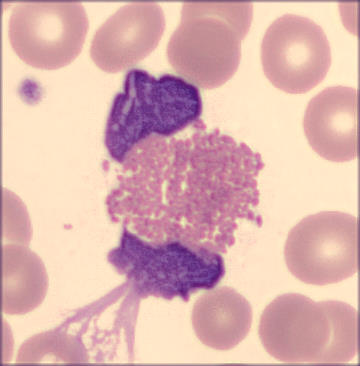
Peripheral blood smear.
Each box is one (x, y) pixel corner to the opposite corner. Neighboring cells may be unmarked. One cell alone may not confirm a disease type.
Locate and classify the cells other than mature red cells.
Lysed cell: (101, 69) to (261, 300)